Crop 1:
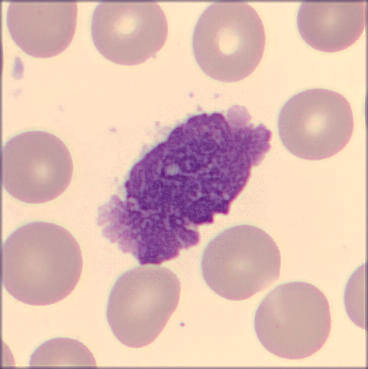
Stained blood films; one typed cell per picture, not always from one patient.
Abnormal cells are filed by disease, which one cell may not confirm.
Lysed cell.
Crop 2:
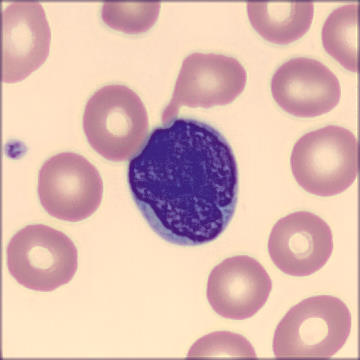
Undifferentiated blast.